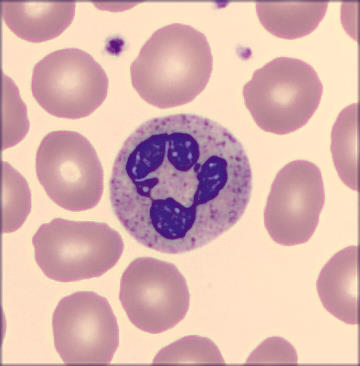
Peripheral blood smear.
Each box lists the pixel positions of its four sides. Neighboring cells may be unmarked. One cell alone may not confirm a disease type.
left=107, top=112, right=252, bottom=257: neutrophil